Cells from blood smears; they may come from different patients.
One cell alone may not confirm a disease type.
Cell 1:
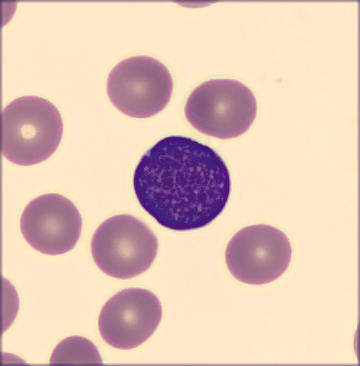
Follicular lymphoma cell.
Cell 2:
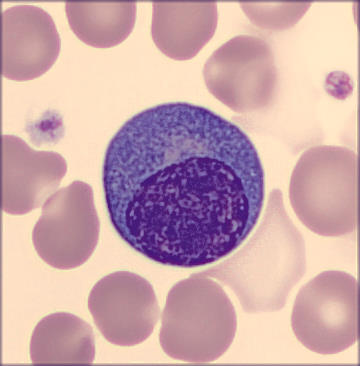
Hyperbasophilic/activated lymphocyte.
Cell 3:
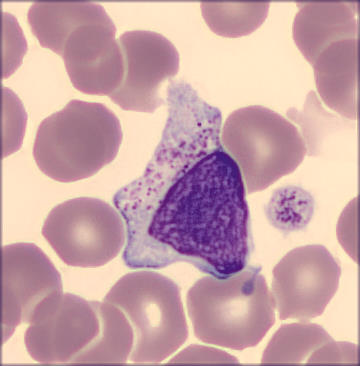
Large granular lymphocyte.